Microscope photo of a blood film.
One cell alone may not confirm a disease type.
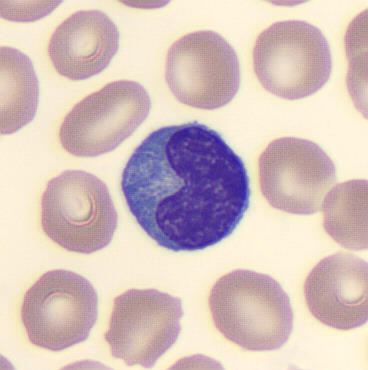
Hyperbasophilic/activated lymphocyte.